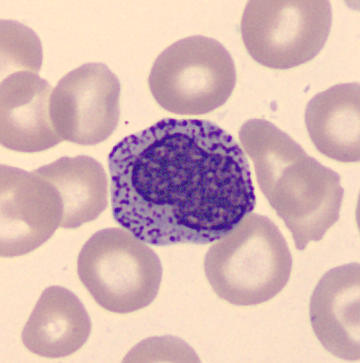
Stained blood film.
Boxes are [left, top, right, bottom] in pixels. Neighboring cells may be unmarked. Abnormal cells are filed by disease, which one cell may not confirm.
[106, 114, 255, 246]: metamyelocyte